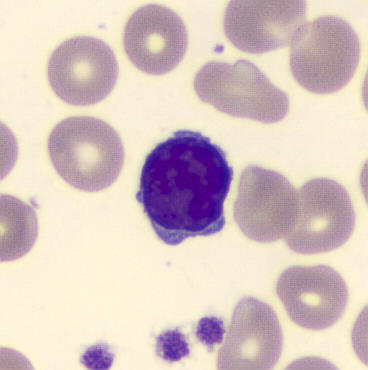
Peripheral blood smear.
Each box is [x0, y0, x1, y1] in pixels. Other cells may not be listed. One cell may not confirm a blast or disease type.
[134, 125, 235, 247]: lymphocyte